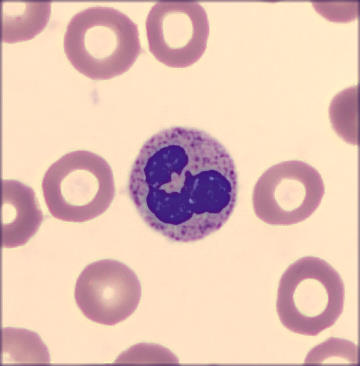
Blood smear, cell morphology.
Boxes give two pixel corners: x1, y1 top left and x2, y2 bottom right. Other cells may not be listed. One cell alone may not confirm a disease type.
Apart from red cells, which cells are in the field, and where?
Neutrophil: x1=127 y1=123 x2=239 y2=245